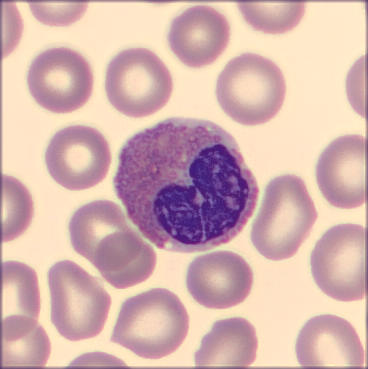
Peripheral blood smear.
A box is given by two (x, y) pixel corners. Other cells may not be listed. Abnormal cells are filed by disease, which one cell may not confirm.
Eosinophil: (112, 115)-(260, 255)